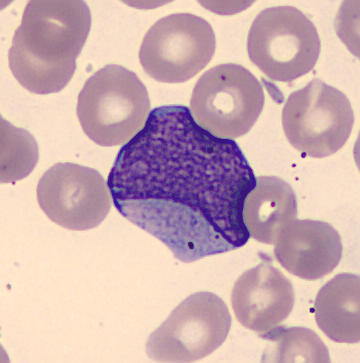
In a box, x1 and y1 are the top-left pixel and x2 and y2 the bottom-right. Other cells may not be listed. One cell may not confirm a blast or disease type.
Stained blood film.
Myeloblast: x1=104 y1=105 x2=257 y2=263